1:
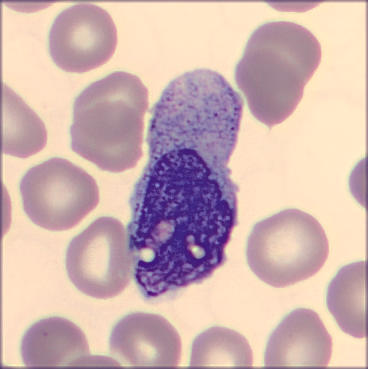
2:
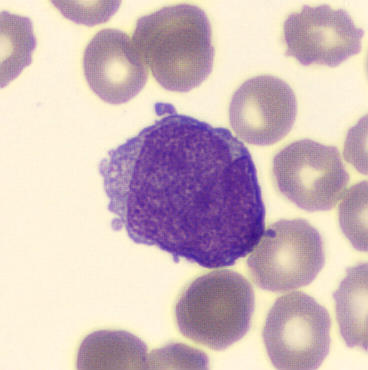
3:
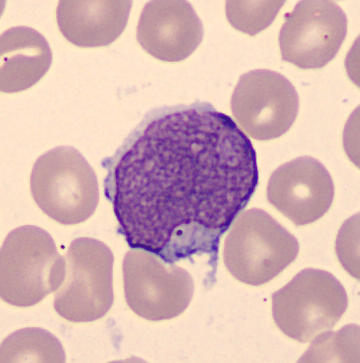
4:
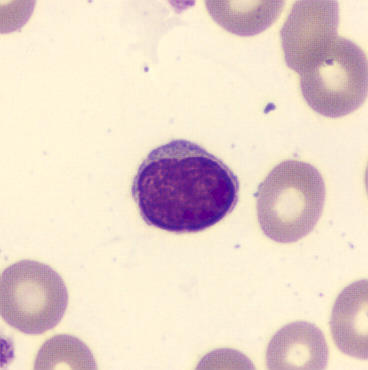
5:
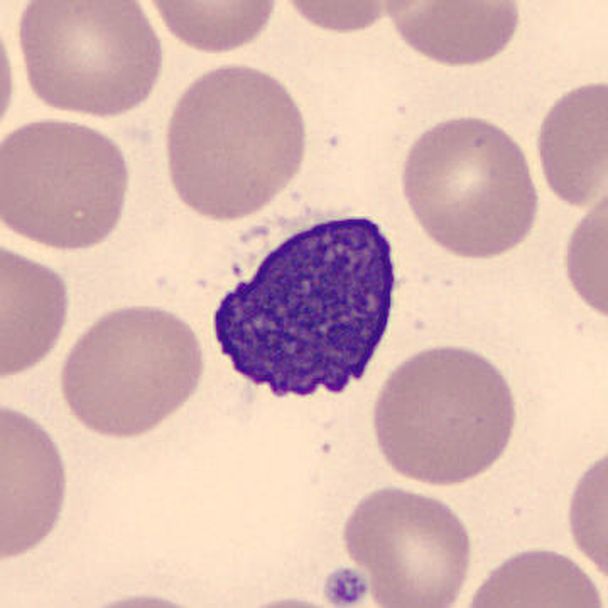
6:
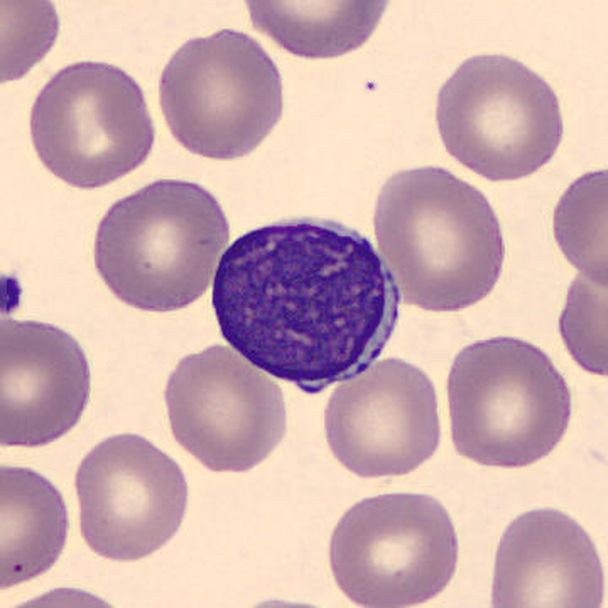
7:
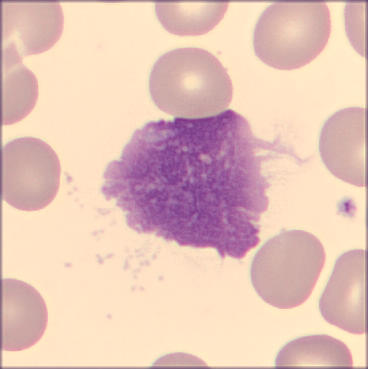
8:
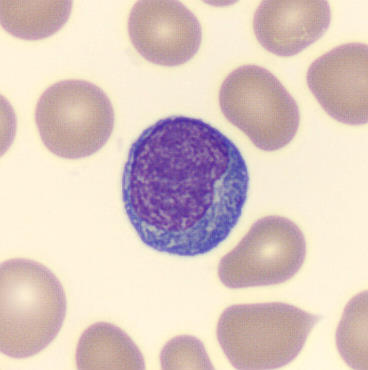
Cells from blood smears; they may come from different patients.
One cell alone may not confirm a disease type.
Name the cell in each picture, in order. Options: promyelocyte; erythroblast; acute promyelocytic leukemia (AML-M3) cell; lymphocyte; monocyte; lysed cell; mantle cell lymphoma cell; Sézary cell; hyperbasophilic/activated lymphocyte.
1: monocyte
2: acute promyelocytic leukemia (AML-M3) cell
3: mantle cell lymphoma cell
4: lymphocyte
5: lysed cell
6: lymphocyte
7: lysed cell
8: hyperbasophilic/activated lymphocyte